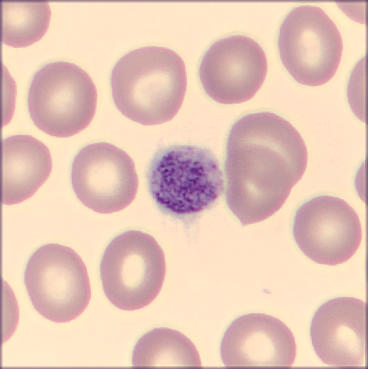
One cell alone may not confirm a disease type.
Peripheral blood smear.
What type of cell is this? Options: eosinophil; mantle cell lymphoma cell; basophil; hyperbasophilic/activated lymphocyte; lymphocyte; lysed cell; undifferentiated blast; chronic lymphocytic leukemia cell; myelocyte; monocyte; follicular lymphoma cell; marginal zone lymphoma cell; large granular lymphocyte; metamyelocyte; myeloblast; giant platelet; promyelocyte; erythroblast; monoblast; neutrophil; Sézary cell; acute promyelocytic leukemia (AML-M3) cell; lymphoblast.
Giant platelet.